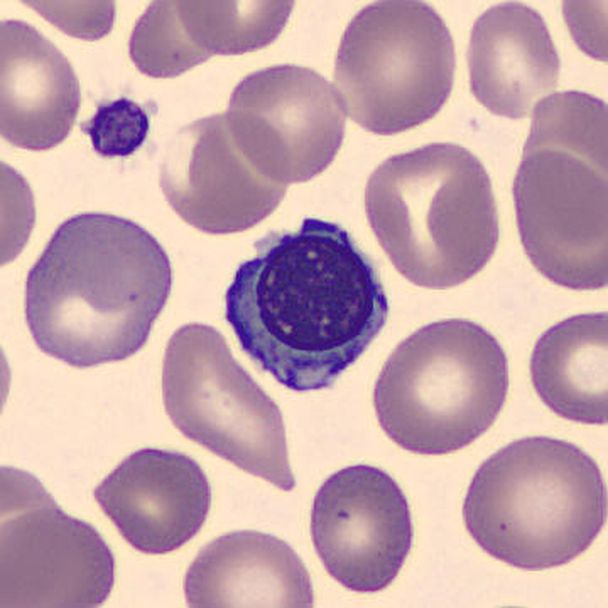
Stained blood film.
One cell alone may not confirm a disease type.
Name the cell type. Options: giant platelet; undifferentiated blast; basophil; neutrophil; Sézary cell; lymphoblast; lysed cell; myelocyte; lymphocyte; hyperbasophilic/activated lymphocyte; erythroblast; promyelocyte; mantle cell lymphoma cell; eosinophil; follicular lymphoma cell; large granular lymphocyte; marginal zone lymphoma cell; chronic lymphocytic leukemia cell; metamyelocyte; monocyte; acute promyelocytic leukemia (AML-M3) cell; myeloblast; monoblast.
Erythroblast.